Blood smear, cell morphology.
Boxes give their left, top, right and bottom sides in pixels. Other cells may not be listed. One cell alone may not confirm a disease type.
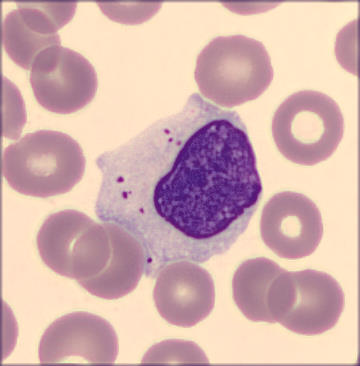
left=94, top=95, right=262, bottom=282: large granular lymphocyte